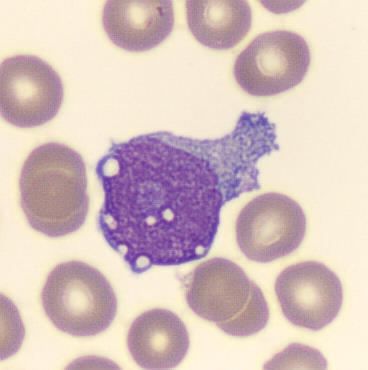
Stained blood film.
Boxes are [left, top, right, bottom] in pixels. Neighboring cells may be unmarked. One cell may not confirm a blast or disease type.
Undifferentiated blast: [90, 120, 271, 274]